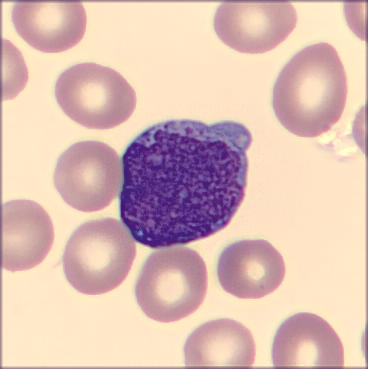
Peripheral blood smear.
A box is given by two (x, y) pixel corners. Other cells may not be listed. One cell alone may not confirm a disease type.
Myeloblast: (116, 114)-(251, 251)